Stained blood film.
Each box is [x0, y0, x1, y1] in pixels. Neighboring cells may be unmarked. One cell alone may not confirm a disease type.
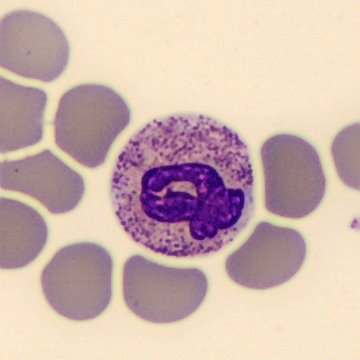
Neutrophil: [107, 110, 257, 261]